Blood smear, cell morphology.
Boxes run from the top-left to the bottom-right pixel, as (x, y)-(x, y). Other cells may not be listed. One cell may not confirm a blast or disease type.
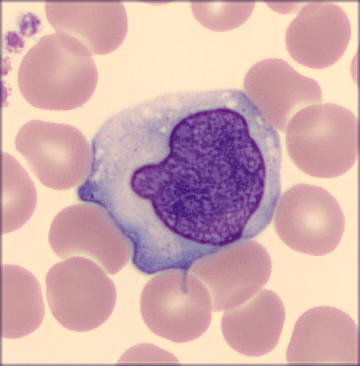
Hyperbasophilic/activated lymphocyte: (80, 85)-(280, 276)